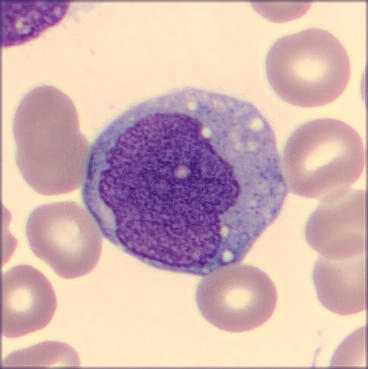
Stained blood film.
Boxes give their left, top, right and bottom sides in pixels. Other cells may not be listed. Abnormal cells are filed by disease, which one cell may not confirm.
left=79, top=84, right=288, bottom=279: monoblast